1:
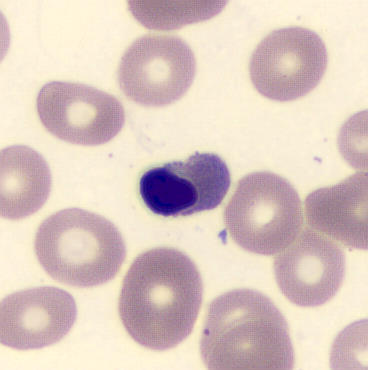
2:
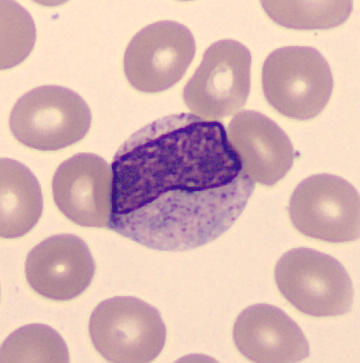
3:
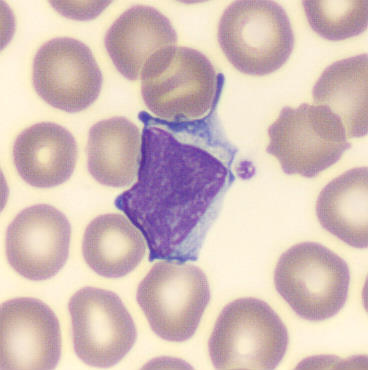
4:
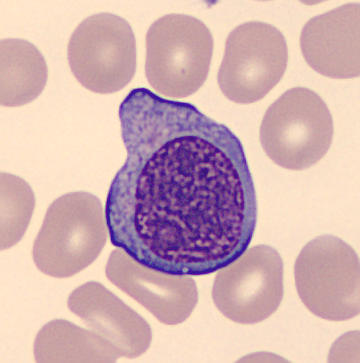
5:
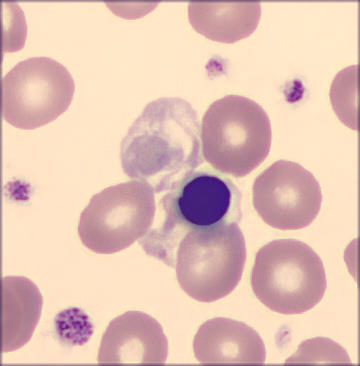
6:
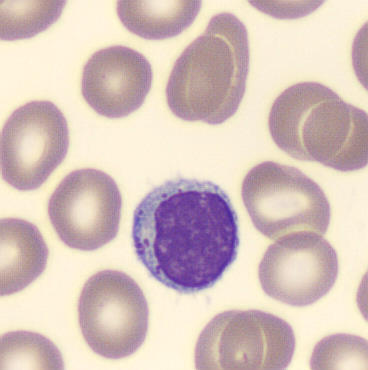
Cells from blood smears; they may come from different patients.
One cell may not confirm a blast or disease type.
1: erythroblast
2: metamyelocyte
3: hyperbasophilic/activated lymphocyte
4: hyperbasophilic/activated lymphocyte
5: erythroblast
6: large granular lymphocyte